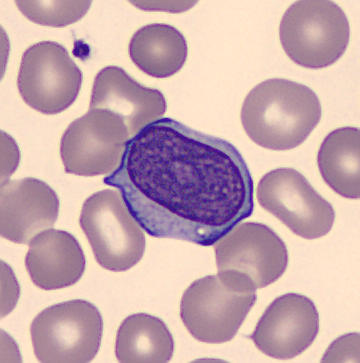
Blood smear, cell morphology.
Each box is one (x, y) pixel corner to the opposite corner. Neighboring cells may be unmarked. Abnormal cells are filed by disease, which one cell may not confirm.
(111, 115) to (253, 246): hyperbasophilic/activated lymphocyte